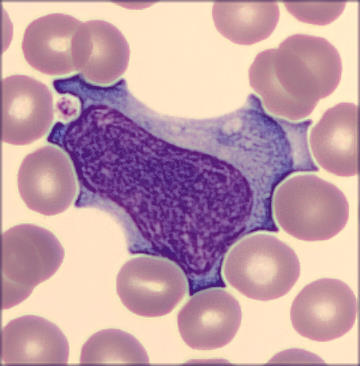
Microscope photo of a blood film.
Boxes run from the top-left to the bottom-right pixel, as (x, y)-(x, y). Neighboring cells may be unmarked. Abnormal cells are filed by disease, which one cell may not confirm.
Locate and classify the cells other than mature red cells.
Hyperbasophilic/activated lymphocyte: (49, 79)-(297, 293)